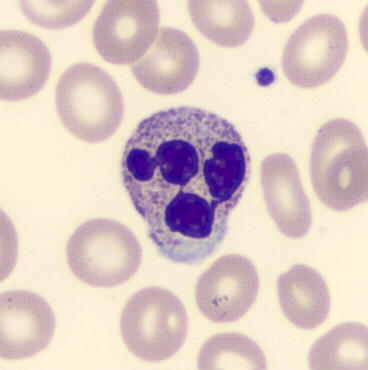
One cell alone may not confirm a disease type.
Microscope photo of a blood film.
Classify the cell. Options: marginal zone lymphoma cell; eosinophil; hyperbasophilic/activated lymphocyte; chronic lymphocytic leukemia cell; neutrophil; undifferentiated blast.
Neutrophil.